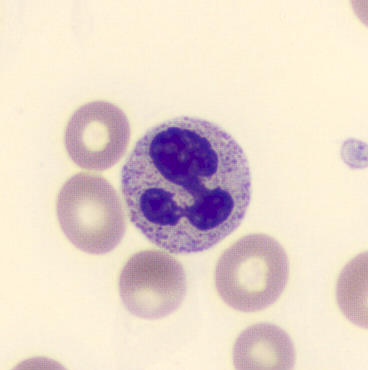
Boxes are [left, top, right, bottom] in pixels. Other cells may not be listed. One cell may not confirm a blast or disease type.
Peripheral blood smear.
Neutrophil: [120, 114, 255, 257]